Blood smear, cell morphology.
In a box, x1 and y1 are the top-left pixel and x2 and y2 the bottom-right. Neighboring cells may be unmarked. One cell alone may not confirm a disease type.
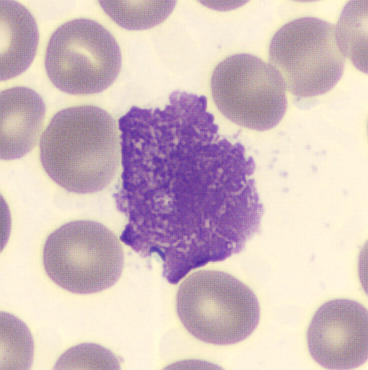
x1=111 y1=87 x2=263 y2=287: lysed cell